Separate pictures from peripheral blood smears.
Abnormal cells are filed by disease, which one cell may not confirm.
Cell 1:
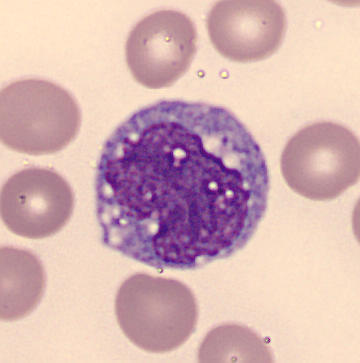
Monoblast.
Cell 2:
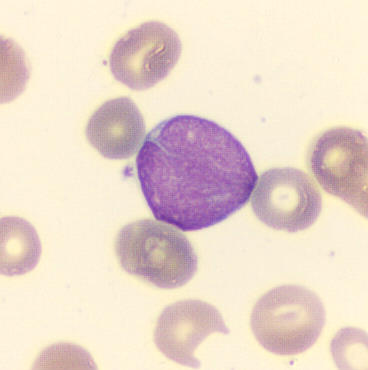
Lymphoblast.
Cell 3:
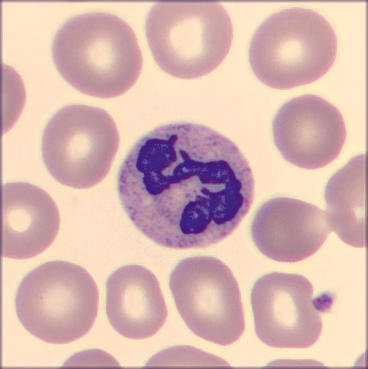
Neutrophil.